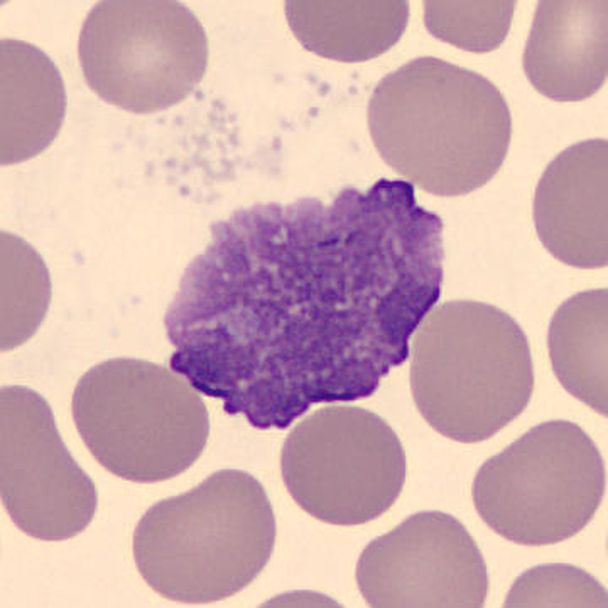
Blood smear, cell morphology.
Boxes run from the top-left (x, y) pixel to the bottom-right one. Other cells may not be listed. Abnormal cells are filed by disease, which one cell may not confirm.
(161, 183) to (447, 434): lysed cell